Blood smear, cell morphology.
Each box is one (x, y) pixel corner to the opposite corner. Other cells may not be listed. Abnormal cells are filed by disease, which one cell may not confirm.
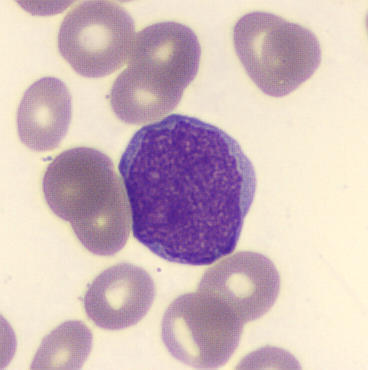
Myeloblast: (116, 112) to (259, 268)